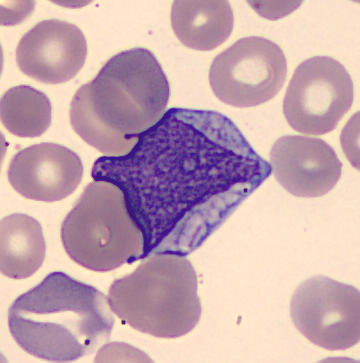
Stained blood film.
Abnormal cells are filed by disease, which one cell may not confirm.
The cell is a myeloblast.